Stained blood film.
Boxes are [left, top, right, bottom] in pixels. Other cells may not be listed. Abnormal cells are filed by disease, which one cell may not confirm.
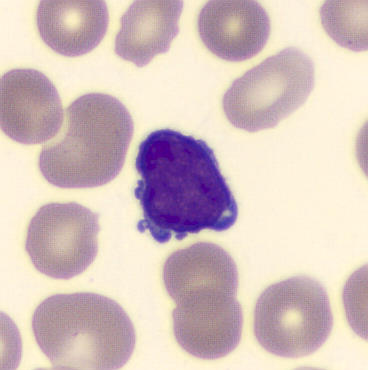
[132, 124, 240, 243]: lymphocyte